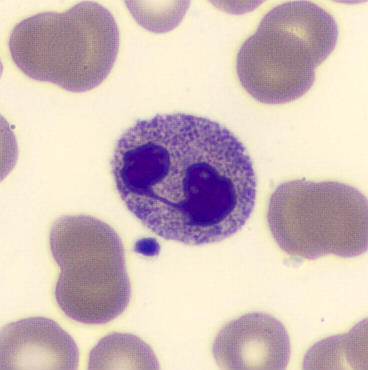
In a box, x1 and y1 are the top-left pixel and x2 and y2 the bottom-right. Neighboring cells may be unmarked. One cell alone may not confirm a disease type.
Peripheral blood smear.
Neutrophil: x1=108 y1=106 x2=260 y2=247